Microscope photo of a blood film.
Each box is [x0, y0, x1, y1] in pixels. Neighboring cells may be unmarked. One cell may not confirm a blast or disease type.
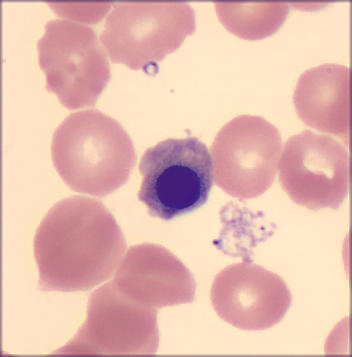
[137, 134, 213, 221]: erythroblast